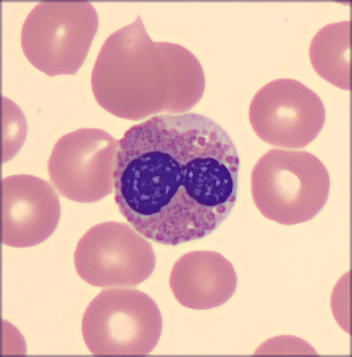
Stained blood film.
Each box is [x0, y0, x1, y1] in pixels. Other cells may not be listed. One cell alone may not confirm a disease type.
[112, 112, 244, 248]: eosinophil